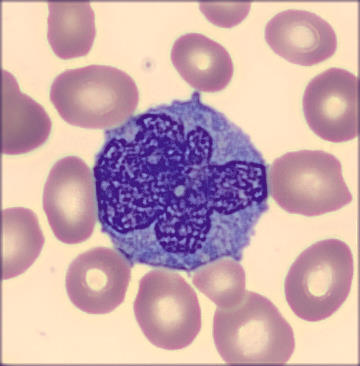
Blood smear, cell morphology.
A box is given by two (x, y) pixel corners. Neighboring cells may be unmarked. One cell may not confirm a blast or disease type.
Monocyte: (89, 94)-(267, 279)